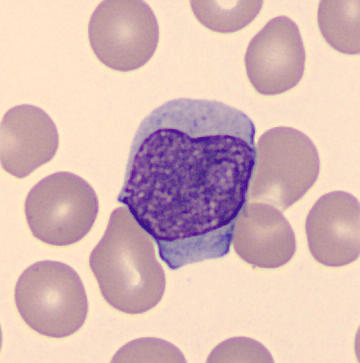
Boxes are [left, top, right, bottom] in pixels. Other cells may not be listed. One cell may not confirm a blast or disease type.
Peripheral blood smear.
Chronic lymphocytic leukemia cell: [117, 98, 257, 270]